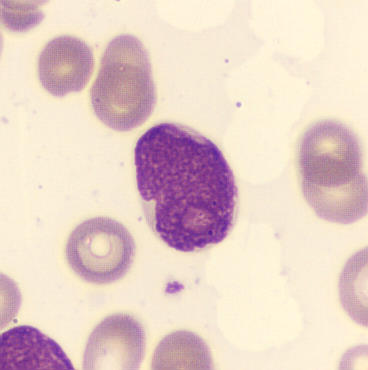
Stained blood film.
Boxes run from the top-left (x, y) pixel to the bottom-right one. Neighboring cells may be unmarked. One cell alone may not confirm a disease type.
(131, 118) to (241, 254): lymphoblast